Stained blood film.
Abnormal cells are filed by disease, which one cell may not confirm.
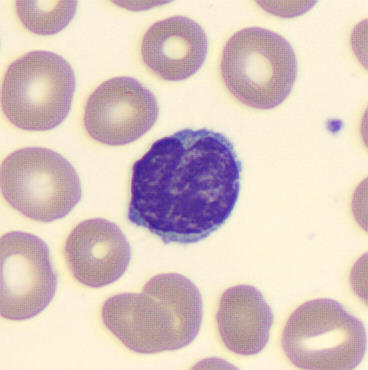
Chronic lymphocytic leukemia cell.